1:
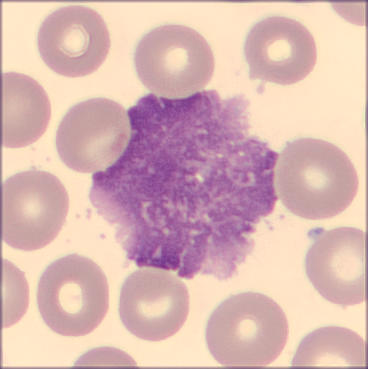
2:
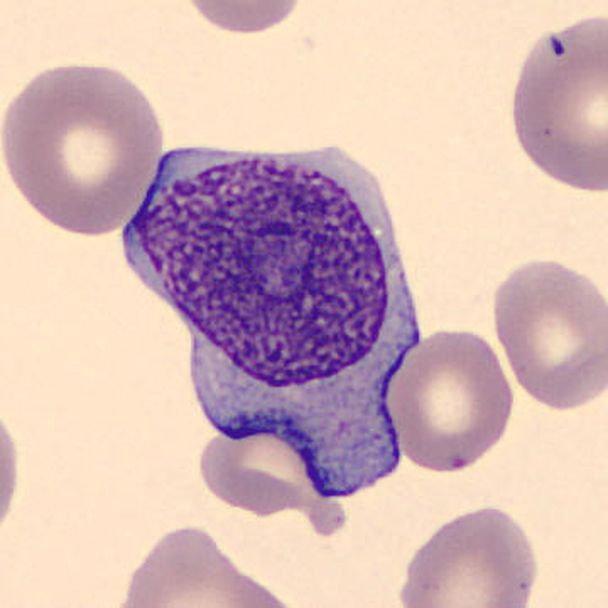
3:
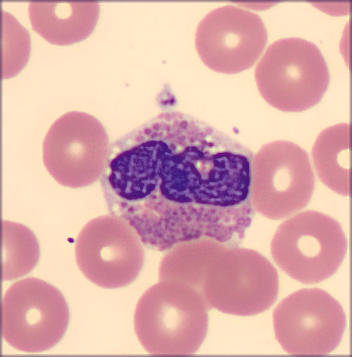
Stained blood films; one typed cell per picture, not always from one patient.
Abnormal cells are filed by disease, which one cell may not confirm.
1: lysed cell
2: myeloblast
3: eosinophil